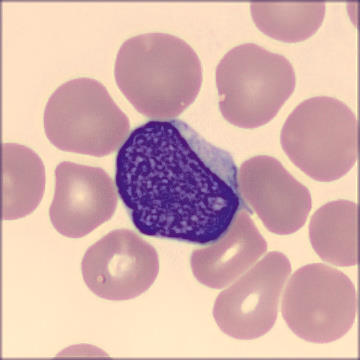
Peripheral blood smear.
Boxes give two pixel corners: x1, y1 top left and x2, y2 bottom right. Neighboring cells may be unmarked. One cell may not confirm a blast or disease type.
Undifferentiated blast: x1=113 y1=117 x2=241 y2=245